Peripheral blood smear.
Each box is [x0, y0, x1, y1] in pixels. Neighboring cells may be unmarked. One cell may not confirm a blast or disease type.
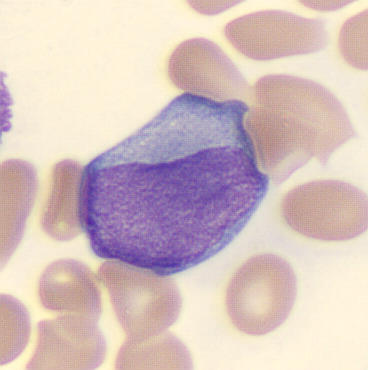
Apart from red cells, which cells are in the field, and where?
Myeloblast: [76, 87, 270, 281]